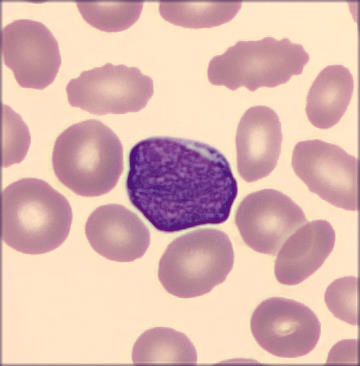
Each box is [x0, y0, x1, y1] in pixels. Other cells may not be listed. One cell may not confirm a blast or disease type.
Blood smear, cell morphology.
Lymphoblast: [124, 133, 237, 234]